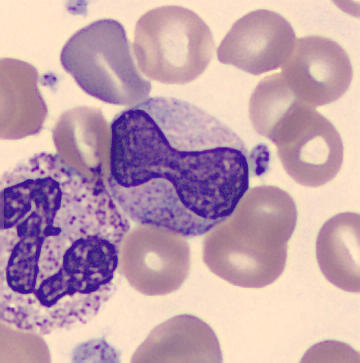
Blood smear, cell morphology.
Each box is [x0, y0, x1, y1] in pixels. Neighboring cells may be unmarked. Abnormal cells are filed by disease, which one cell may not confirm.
Metamyelocyte: [104, 95, 249, 239]